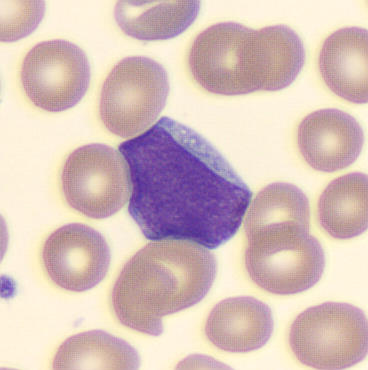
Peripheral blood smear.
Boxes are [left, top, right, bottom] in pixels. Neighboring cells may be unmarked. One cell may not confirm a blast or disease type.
Lymphoblast: [114, 111, 253, 252]